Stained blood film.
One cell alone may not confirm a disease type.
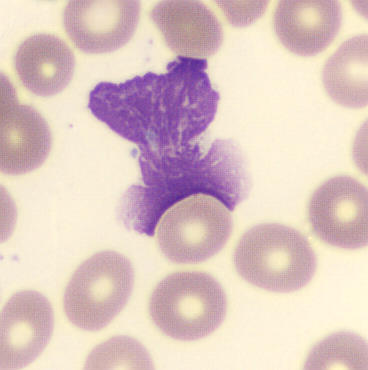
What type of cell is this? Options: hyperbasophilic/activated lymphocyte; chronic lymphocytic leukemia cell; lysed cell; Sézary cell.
The cell is a lysed cell.